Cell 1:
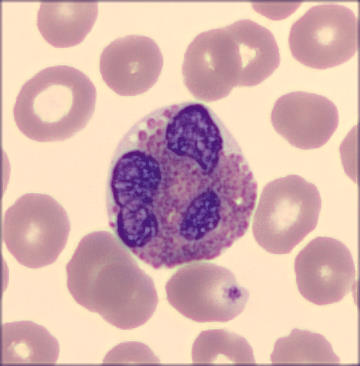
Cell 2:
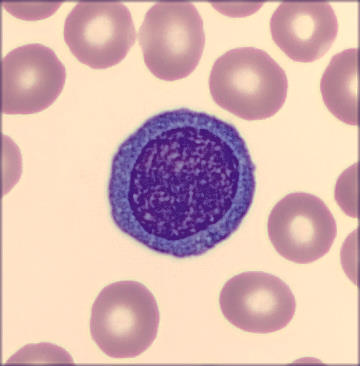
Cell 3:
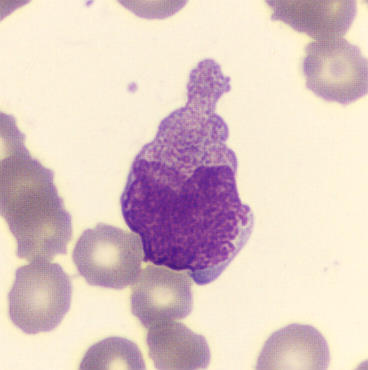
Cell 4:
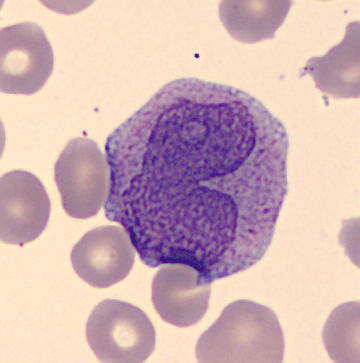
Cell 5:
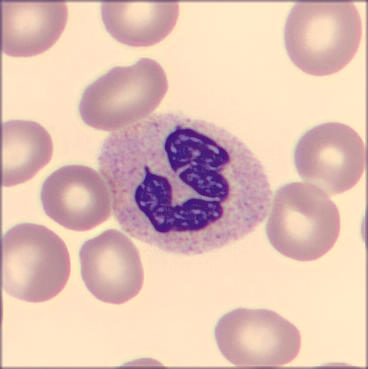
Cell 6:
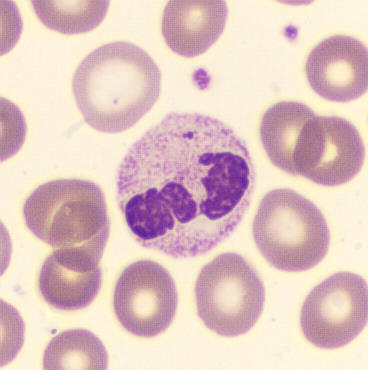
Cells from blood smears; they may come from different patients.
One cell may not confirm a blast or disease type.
Cell 1: eosinophil
Cell 2: hyperbasophilic/activated lymphocyte
Cell 3: acute promyelocytic leukemia (AML-M3) cell
Cell 4: acute promyelocytic leukemia (AML-M3) cell
Cell 5: neutrophil
Cell 6: neutrophil